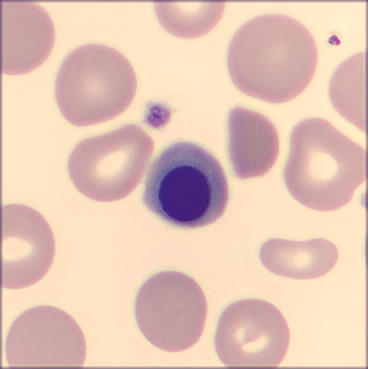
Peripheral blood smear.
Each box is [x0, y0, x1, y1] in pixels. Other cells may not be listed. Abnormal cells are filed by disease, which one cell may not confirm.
[141, 141, 230, 229]: erythroblast